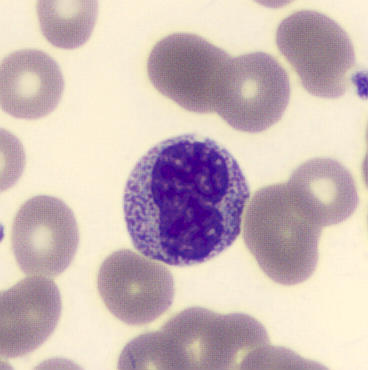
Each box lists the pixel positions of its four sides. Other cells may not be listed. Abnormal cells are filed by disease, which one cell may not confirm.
Blood smear, cell morphology.
Metamyelocyte: left=121, top=133, right=250, bottom=268